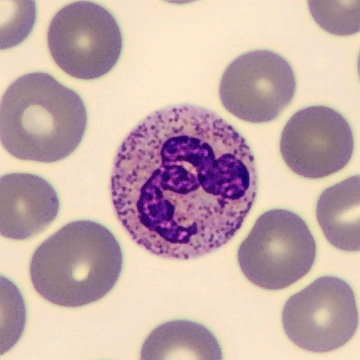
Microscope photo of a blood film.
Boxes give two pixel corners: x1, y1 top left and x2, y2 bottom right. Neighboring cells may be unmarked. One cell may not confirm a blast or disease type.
x1=107 y1=101 x2=261 y2=263: neutrophil